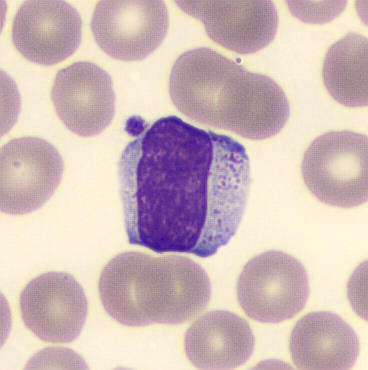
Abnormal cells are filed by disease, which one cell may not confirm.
Blood smear, cell morphology.
Lymphocyte.